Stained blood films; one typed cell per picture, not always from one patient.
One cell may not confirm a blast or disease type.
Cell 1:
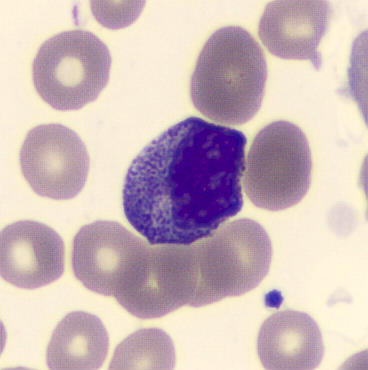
Promyelocyte.
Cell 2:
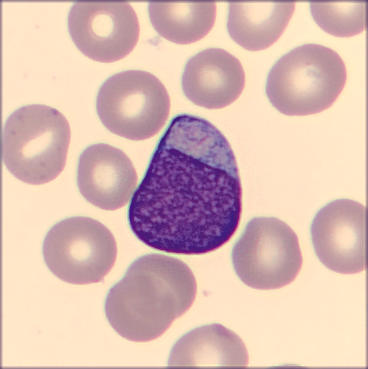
Myeloblast.
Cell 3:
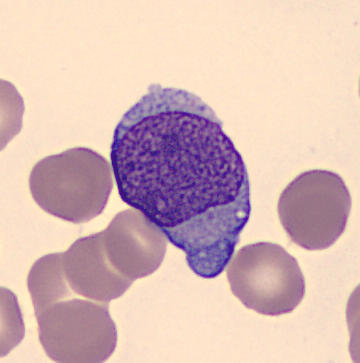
Myeloblast.
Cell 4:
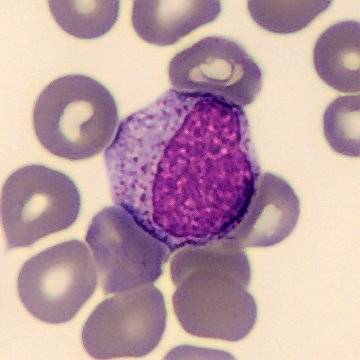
Myelocyte.
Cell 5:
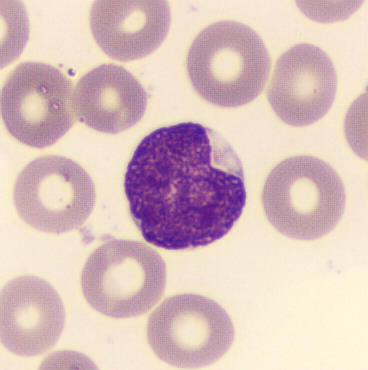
Myeloblast.
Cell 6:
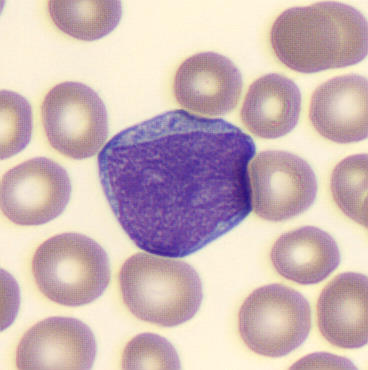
Myeloblast.